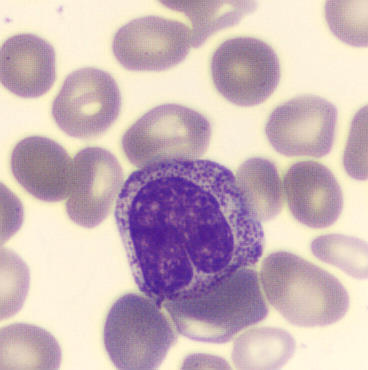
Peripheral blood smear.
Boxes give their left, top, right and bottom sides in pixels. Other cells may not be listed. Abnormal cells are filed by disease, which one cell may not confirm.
Metamyelocyte: left=112, top=150, right=266, bottom=340